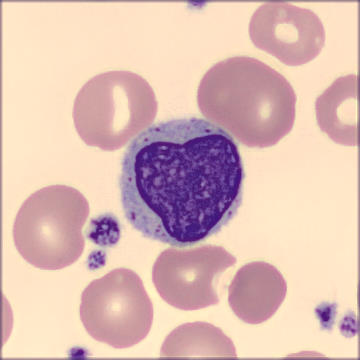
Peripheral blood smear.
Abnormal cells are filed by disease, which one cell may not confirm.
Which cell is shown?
This is a large granular lymphocyte.